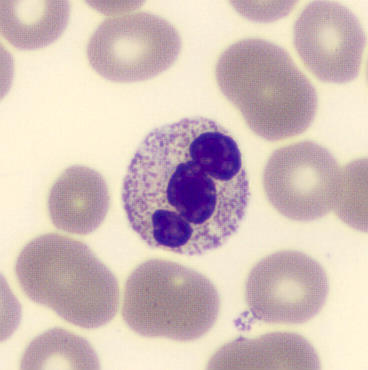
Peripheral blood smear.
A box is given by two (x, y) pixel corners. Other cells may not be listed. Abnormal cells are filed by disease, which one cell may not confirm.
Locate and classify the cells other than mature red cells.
Neutrophil: (120, 115)-(253, 259)